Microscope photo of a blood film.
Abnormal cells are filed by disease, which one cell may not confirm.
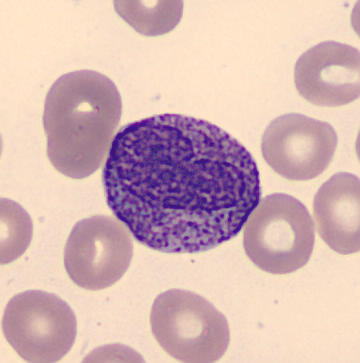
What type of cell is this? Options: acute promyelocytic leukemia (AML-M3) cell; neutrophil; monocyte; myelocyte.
Myelocyte.